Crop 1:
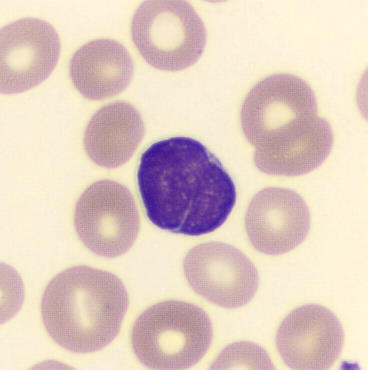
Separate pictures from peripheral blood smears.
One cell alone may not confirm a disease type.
Mantle cell lymphoma cell.
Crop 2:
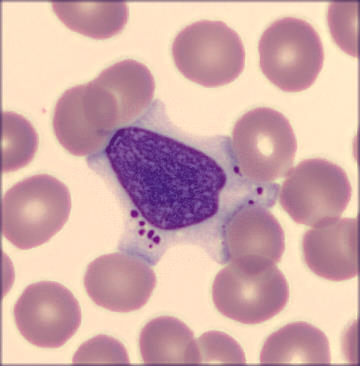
Large granular lymphocyte.
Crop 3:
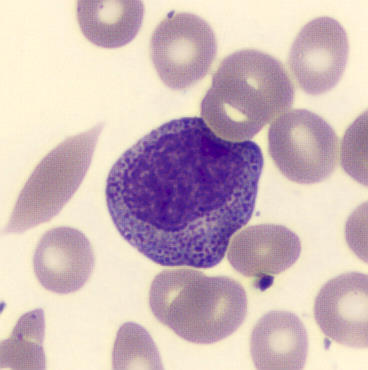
Promyelocyte.
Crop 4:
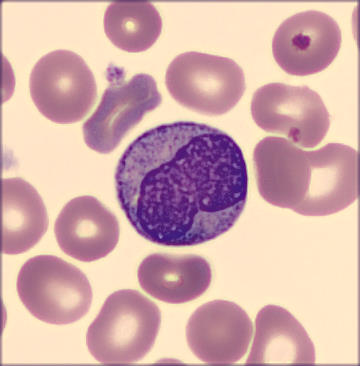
Metamyelocyte.